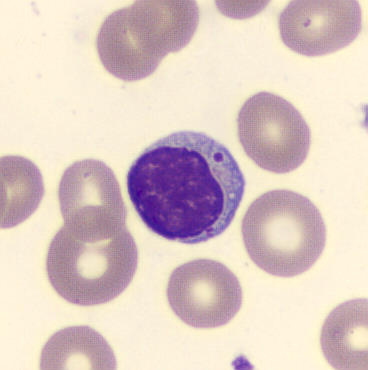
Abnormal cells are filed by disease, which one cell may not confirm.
Microscope photo of a blood film.
The cell is a lymphocyte.